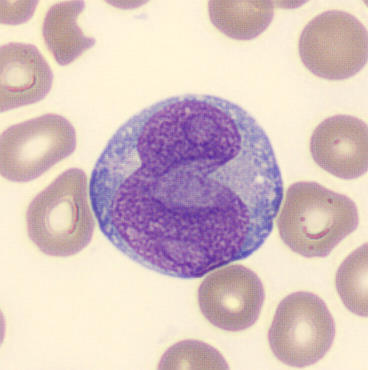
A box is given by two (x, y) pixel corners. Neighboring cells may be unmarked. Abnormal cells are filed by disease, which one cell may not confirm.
Stained blood film.
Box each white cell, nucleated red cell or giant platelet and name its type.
Myeloblast: (88, 87)-(286, 283)